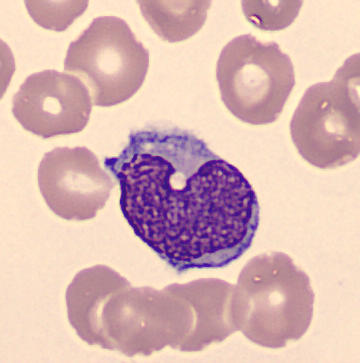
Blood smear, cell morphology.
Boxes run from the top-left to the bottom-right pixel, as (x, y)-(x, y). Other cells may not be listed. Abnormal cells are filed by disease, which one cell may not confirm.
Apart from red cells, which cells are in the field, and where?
Monoblast: (111, 123)-(261, 274)